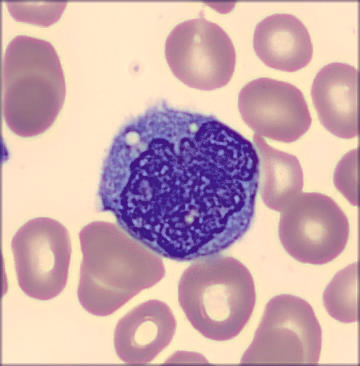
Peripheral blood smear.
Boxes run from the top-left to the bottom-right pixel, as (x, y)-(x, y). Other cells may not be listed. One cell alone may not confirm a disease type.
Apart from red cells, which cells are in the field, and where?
Monocyte: (95, 100)-(260, 263)